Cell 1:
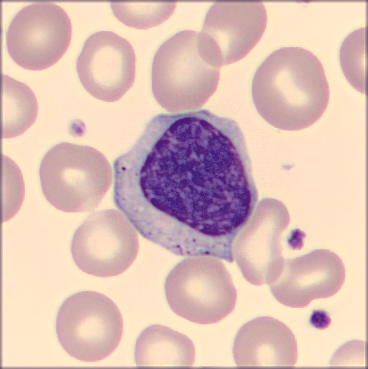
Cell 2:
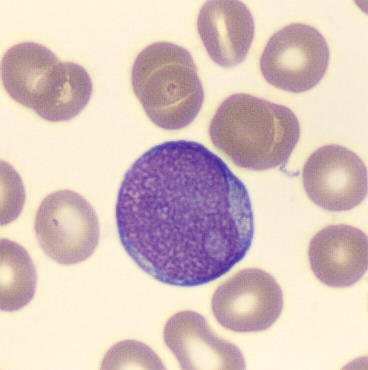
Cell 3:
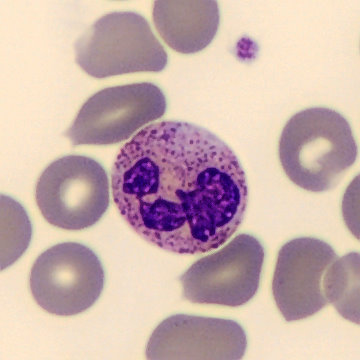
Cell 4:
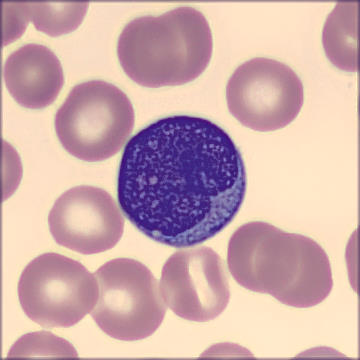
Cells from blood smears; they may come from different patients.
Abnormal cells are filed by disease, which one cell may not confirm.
Cell 1: large granular lymphocyte
Cell 2: undifferentiated blast
Cell 3: neutrophil
Cell 4: myeloblast